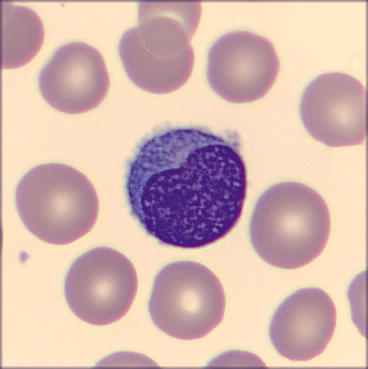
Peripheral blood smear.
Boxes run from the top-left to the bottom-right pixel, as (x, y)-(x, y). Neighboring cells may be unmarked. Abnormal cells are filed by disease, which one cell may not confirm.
Lymphocyte: (122, 122)-(249, 250)